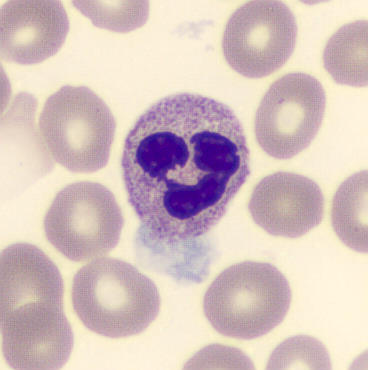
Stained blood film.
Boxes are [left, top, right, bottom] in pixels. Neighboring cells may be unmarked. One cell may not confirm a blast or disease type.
Neutrophil: [120, 87, 252, 288]